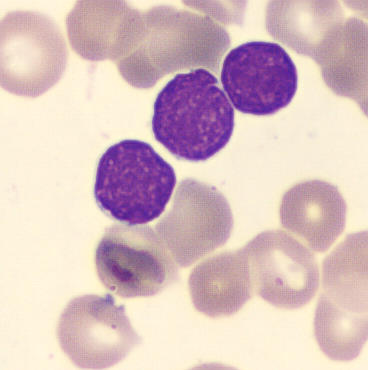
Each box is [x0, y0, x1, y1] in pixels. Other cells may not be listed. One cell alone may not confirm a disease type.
Microscope photo of a blood film.
3 cells are marked: follicular lymphoma cell (3).
[91, 138, 178, 223]: follicular lymphoma cell
[151, 68, 235, 162]: follicular lymphoma cell
[220, 40, 299, 115]: follicular lymphoma cell